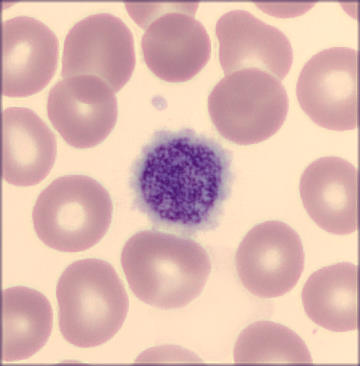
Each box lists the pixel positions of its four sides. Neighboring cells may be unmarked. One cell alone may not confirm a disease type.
Peripheral blood smear.
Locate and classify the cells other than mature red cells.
Giant platelet: left=131, top=126, right=232, bottom=235